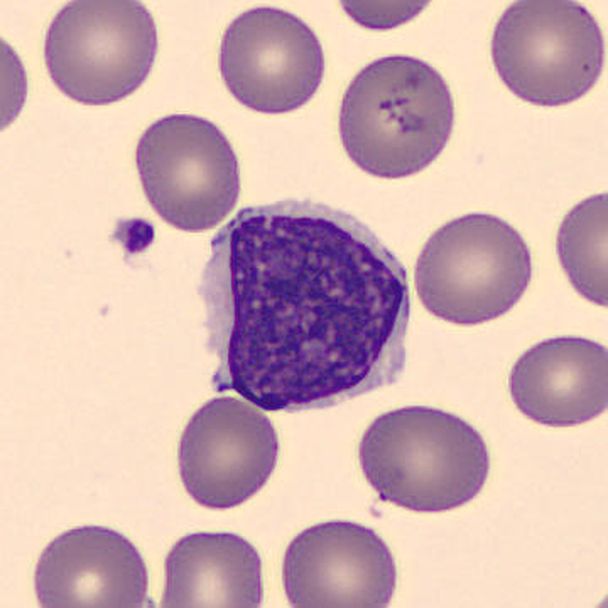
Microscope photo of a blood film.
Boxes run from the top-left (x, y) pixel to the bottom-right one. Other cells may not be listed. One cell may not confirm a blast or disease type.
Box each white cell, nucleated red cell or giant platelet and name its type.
Marginal zone lymphoma cell: (202, 194) to (414, 414)